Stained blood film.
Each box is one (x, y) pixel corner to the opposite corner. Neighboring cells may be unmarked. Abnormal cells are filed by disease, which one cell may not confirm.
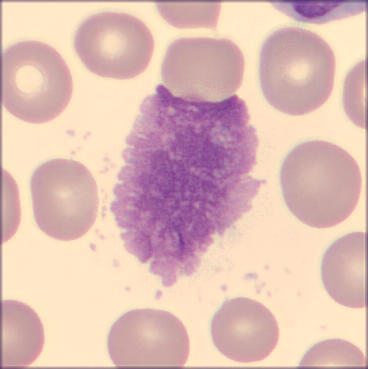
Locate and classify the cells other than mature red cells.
Lysed cell: (111, 86) to (258, 286)